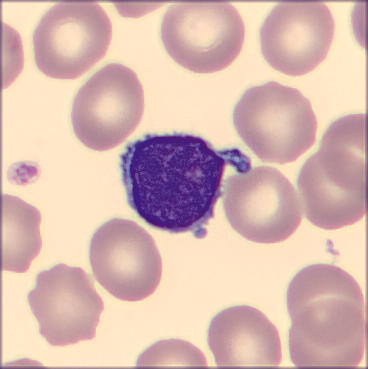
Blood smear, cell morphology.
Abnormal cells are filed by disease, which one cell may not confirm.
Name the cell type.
This is a lymphocyte.